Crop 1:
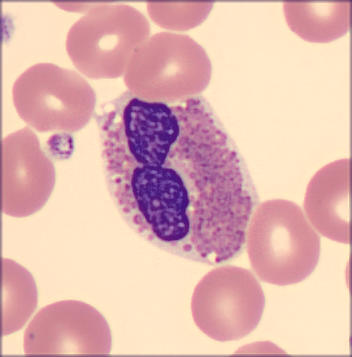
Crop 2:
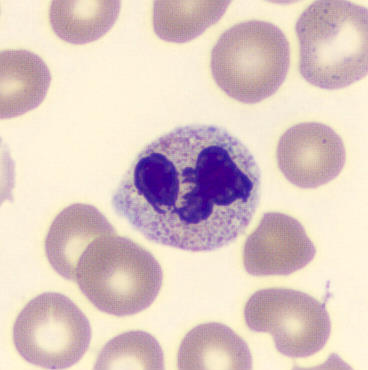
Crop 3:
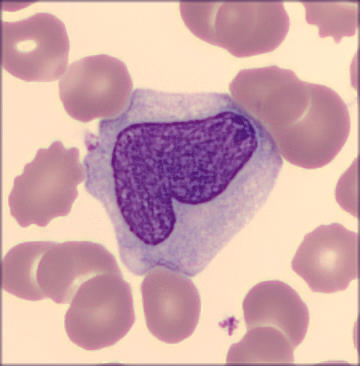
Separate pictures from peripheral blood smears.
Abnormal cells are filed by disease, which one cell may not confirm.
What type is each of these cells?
Crop 1: eosinophil
Crop 2: neutrophil
Crop 3: monocyte